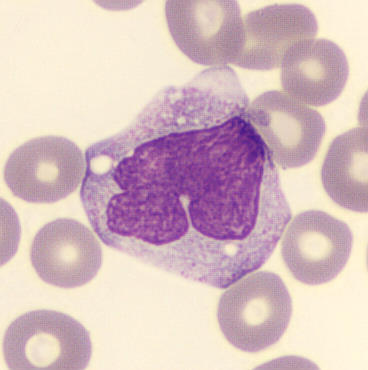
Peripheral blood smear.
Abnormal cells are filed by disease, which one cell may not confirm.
The cell is a monocyte.